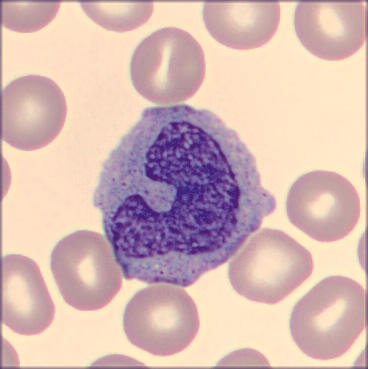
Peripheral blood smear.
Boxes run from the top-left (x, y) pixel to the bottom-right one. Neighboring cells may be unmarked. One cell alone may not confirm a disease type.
Monocyte: (90, 102) to (271, 288)